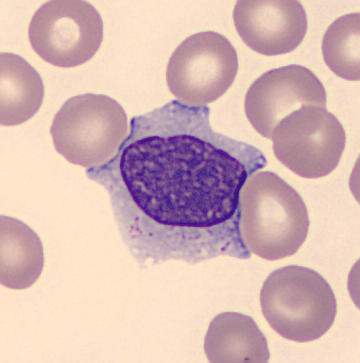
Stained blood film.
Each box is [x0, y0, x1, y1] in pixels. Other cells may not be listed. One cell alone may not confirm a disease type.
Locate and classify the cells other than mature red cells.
Hyperbasophilic/activated lymphocyte: [97, 100, 264, 267]